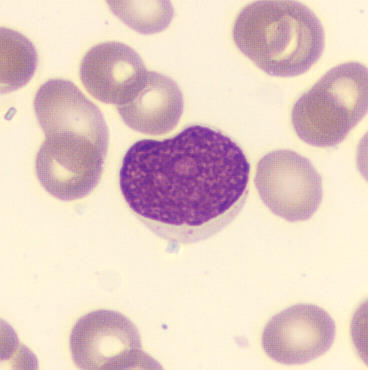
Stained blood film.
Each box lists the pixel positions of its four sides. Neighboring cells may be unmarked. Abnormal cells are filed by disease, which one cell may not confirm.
left=116, top=120, right=255, bottom=246: lymphoblast